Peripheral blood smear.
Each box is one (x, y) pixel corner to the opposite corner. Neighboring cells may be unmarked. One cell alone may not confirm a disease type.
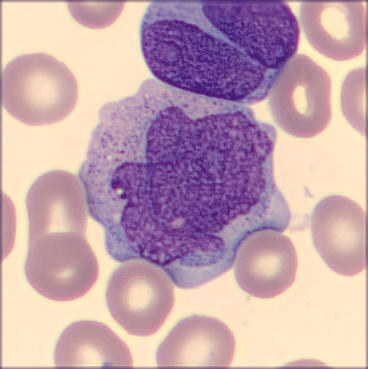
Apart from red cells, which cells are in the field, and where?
Monoblast: (78, 77) to (284, 286)
Monoblast: (129, 0) to (301, 87)